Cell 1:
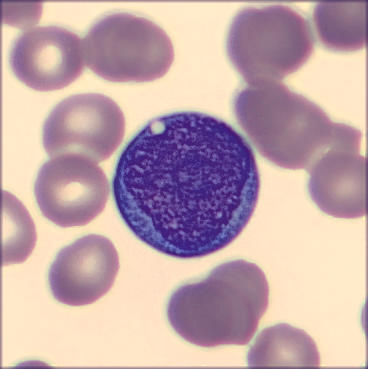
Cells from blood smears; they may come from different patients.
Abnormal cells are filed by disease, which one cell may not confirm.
Lymphoblast.
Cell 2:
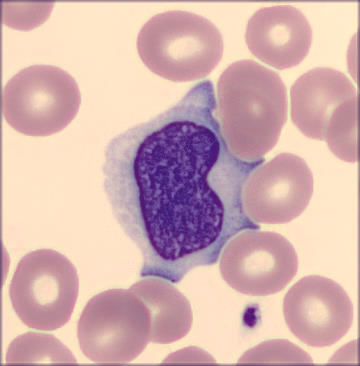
Hyperbasophilic/activated lymphocyte.